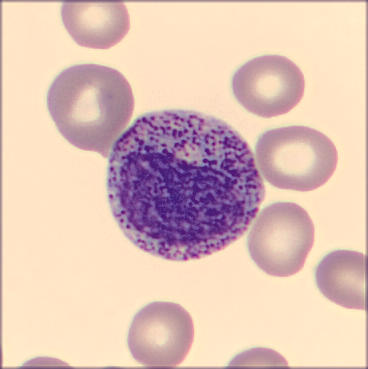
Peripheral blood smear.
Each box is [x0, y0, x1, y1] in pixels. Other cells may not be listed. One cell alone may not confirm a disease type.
Myelocyte: [105, 105, 264, 261]